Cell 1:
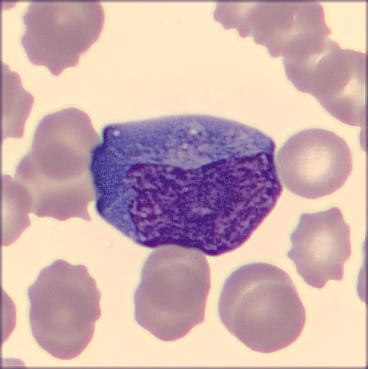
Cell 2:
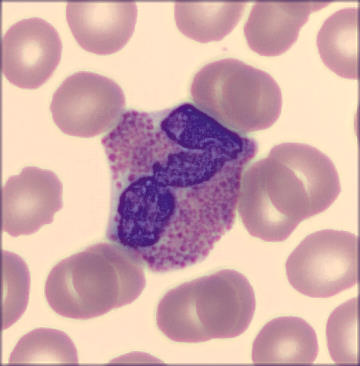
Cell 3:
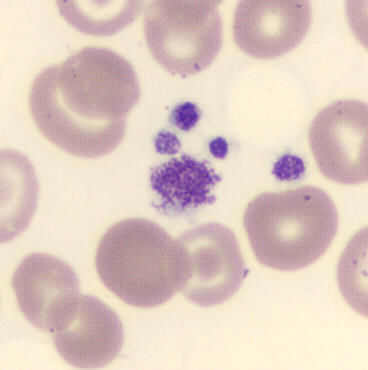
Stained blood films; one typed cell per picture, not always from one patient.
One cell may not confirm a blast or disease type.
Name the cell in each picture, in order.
Cell 1: hyperbasophilic/activated lymphocyte
Cell 2: eosinophil
Cell 3: giant platelet